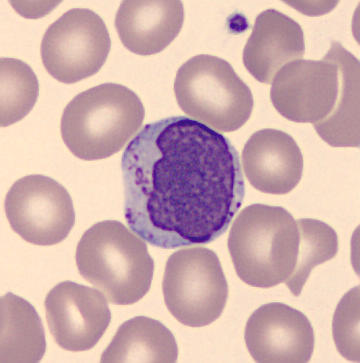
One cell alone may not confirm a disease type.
Peripheral blood smear.
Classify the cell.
Large granular lymphocyte.